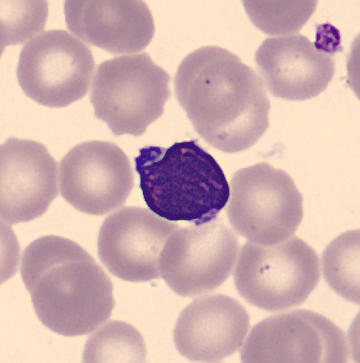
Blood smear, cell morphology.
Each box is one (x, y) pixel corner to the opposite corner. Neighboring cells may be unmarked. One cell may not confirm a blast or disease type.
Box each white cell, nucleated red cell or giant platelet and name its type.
Lymphocyte: (134, 137) to (231, 223)